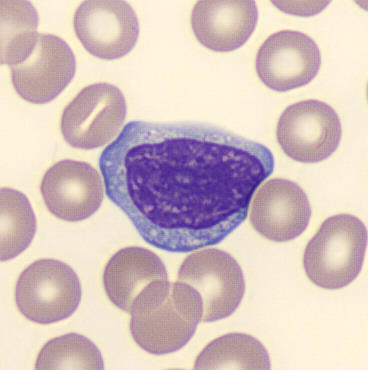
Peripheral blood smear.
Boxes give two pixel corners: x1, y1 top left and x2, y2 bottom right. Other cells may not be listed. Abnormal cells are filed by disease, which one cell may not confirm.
Hyperbasophilic/activated lymphocyte: x1=96 y1=111 x2=276 y2=255